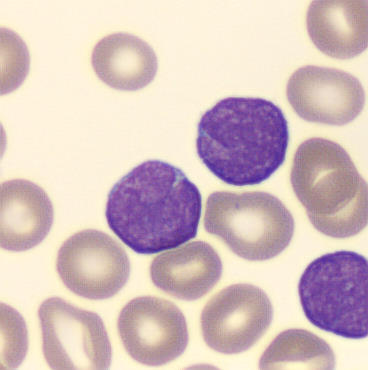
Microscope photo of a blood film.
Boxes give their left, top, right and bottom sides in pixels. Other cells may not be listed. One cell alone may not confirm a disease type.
Follicular lymphoma cell: left=102, top=156, right=204, bottom=255
Follicular lymphoma cell: left=194, top=93, right=290, bottom=187